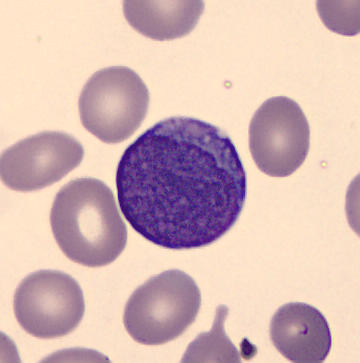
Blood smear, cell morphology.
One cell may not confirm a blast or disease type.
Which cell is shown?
This is a myeloblast.